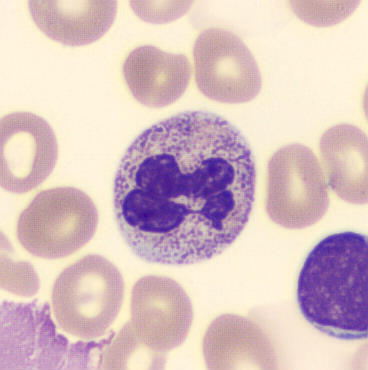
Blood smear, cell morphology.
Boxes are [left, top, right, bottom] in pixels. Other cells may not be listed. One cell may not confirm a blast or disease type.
Neutrophil: [110, 108, 260, 269]
Lysed cell: [292, 214, 368, 359]